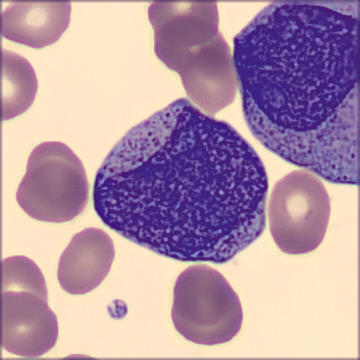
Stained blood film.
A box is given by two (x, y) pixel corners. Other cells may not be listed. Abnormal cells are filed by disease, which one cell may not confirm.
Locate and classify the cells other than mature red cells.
Acute promyelocytic leukemia (AML-M3) cell: (90, 97)-(270, 266)
Acute promyelocytic leukemia (AML-M3) cell: (258, 5)-(348, 204)